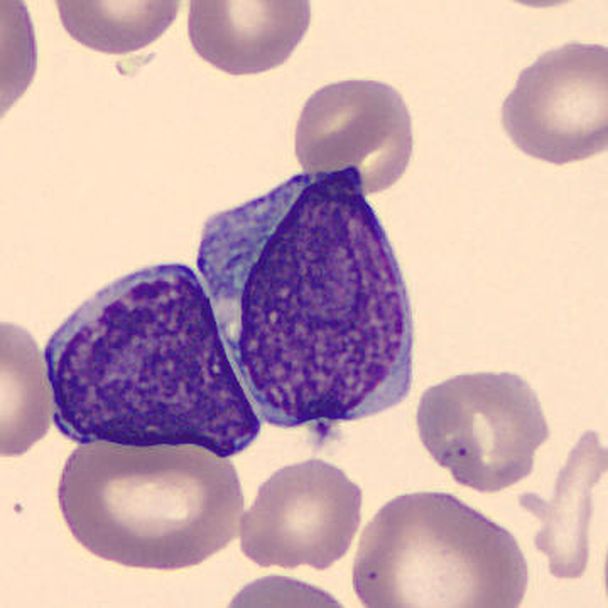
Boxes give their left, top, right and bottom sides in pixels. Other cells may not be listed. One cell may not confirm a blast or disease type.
Blood smear, cell morphology.
Undifferentiated blast: left=42, top=260, right=259, bottom=453
Myeloblast: left=191, top=161, right=418, bottom=430